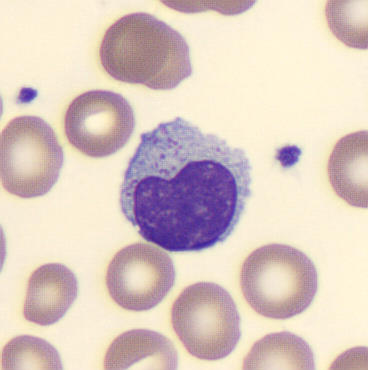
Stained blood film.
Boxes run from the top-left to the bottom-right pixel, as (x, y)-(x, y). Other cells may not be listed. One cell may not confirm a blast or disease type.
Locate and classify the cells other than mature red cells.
Large granular lymphocyte: (117, 116)-(255, 257)